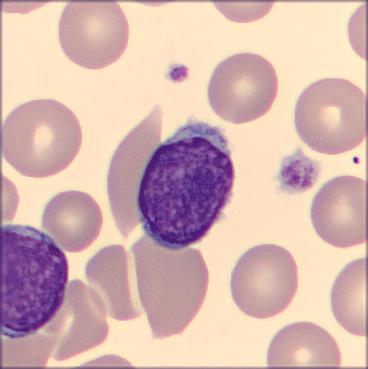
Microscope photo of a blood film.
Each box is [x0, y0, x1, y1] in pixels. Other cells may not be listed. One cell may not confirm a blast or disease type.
[1, 217, 59, 304]: chronic lymphocytic leukemia cell
[136, 120, 235, 249]: chronic lymphocytic leukemia cell